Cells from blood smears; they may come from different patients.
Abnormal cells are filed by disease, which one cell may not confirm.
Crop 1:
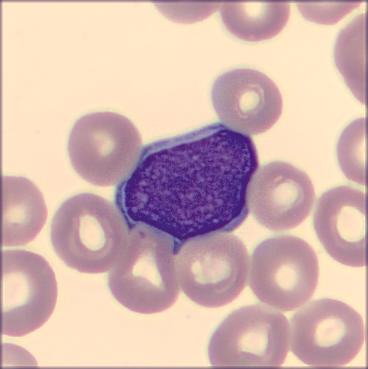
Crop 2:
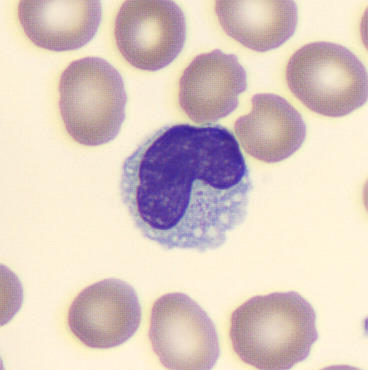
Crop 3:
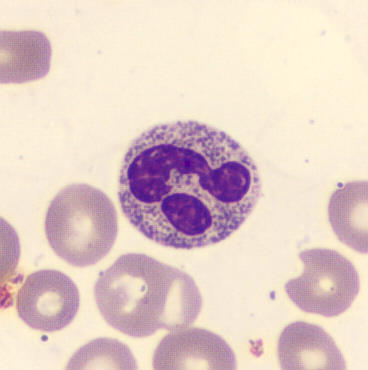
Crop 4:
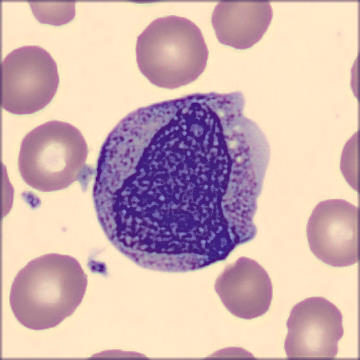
Crop 1: undifferentiated blast
Crop 2: large granular lymphocyte
Crop 3: neutrophil
Crop 4: acute promyelocytic leukemia (AML-M3) cell